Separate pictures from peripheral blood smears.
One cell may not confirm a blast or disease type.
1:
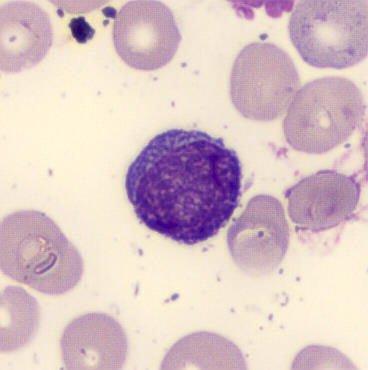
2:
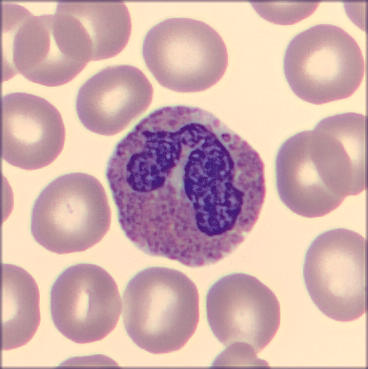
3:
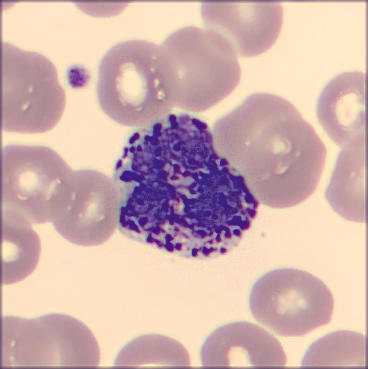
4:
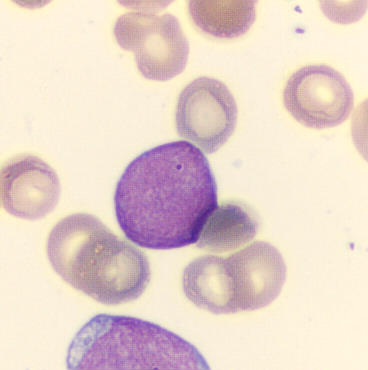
1: lymphoblast
2: eosinophil
3: basophil
4: lymphoblast